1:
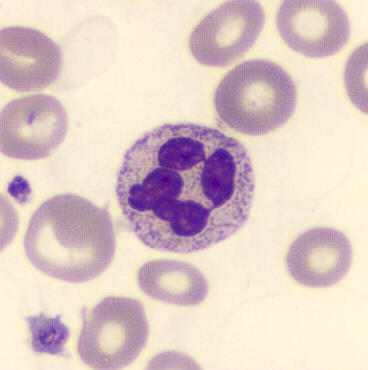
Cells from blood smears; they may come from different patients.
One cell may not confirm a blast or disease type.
Neutrophil.
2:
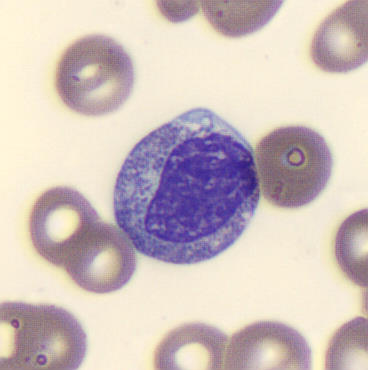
Myelocyte.